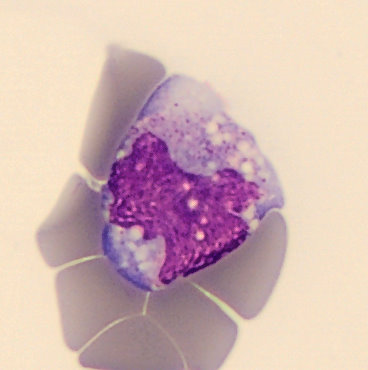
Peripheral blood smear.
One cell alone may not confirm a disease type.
The cell is a monocyte.